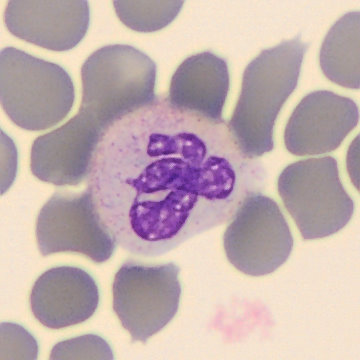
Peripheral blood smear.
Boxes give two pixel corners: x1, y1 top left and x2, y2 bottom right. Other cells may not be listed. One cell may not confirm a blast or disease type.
Neutrophil: x1=85 y1=94 x2=261 y2=259